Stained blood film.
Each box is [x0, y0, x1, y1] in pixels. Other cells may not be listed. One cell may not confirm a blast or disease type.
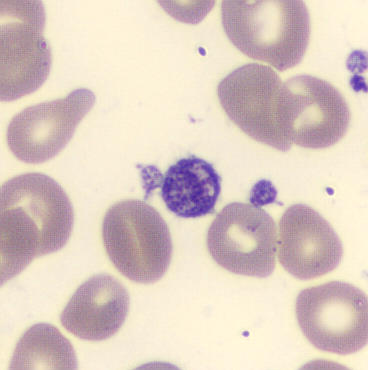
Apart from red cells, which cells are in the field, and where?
Giant platelet: [160, 155, 222, 221]